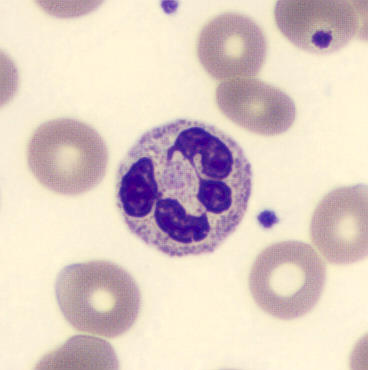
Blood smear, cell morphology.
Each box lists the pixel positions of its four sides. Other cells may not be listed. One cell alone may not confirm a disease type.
Neutrophil: left=112, top=116, right=255, bottom=261